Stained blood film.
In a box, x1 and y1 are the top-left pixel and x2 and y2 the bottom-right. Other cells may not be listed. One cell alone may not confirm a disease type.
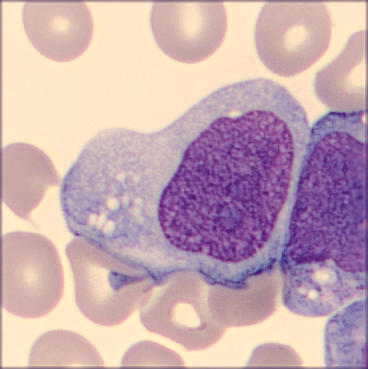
x1=272 y1=102 x2=362 y2=305: monoblast